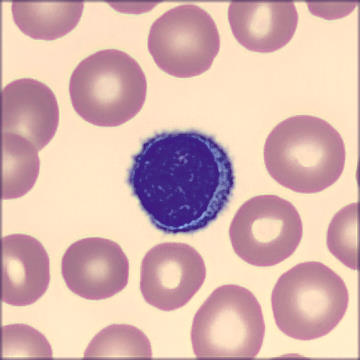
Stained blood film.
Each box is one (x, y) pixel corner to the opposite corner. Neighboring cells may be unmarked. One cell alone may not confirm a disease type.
Chronic lymphocytic leukemia cell: (126, 126) to (237, 235)